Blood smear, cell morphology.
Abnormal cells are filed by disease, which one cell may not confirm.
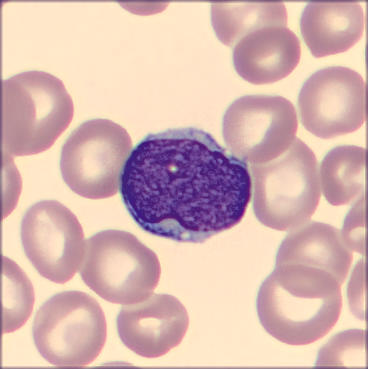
The cell is a lymphoblast.